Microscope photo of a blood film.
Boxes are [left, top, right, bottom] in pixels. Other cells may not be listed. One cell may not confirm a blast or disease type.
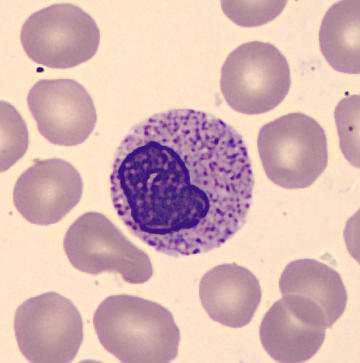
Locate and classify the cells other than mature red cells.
Neutrophil: [108, 104, 255, 256]